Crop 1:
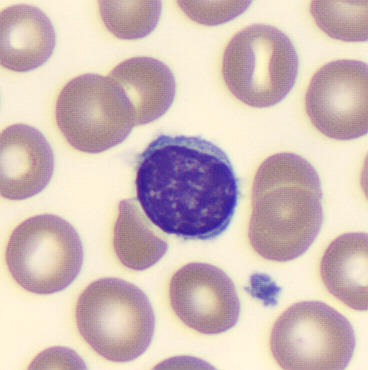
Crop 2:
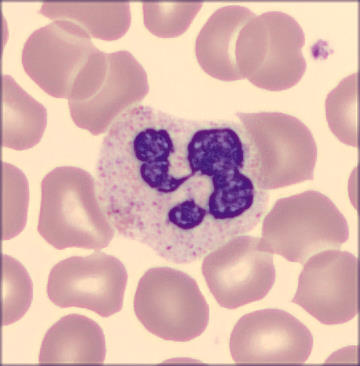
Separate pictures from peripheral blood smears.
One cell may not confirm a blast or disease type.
Crop 1: chronic lymphocytic leukemia cell
Crop 2: neutrophil